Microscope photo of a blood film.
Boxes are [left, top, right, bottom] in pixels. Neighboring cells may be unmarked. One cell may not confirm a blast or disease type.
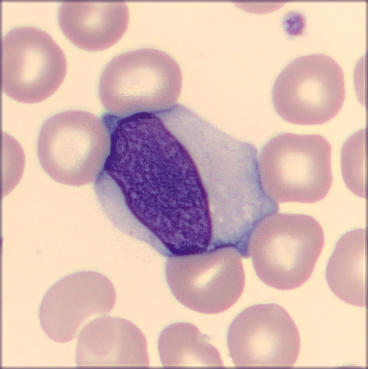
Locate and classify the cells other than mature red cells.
Hyperbasophilic/activated lymphocyte: [90, 99, 272, 261]